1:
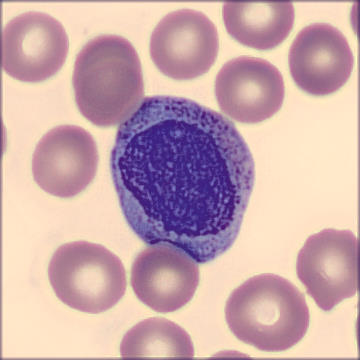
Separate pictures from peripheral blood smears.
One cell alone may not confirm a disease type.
Acute promyelocytic leukemia (AML-M3) cell.
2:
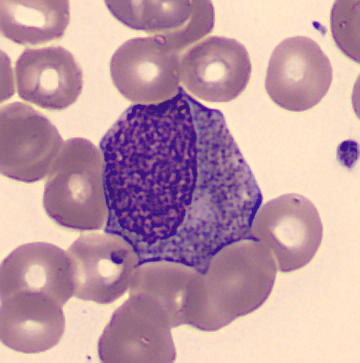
Promyelocyte.
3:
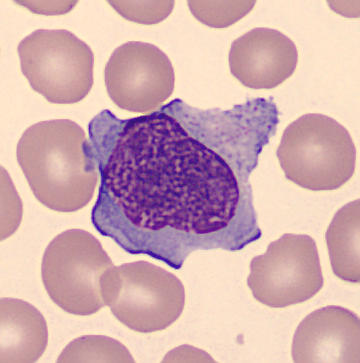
Hyperbasophilic/activated lymphocyte.
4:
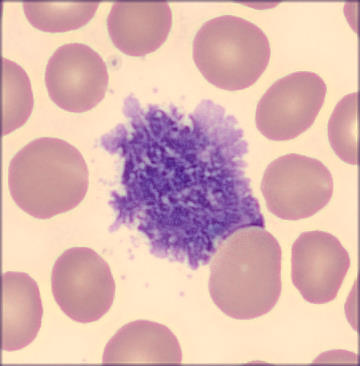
Lysed cell.
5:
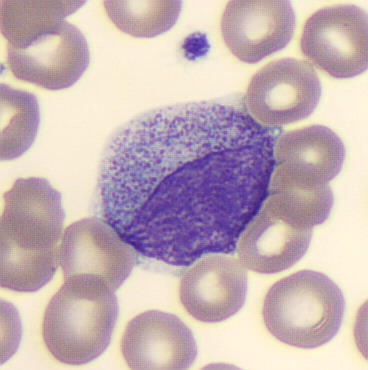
Promyelocyte.
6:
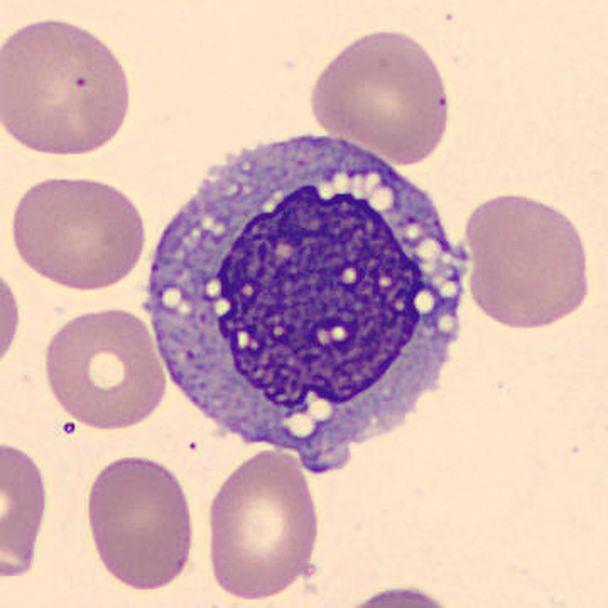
Monoblast.